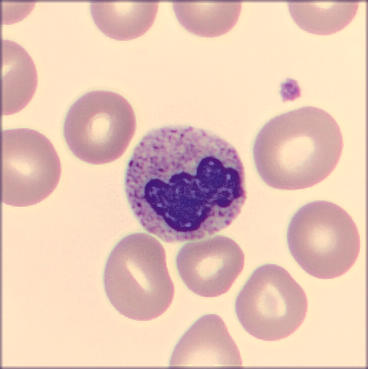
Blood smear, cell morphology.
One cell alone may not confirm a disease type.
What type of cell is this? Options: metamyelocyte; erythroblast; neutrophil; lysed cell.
Neutrophil.